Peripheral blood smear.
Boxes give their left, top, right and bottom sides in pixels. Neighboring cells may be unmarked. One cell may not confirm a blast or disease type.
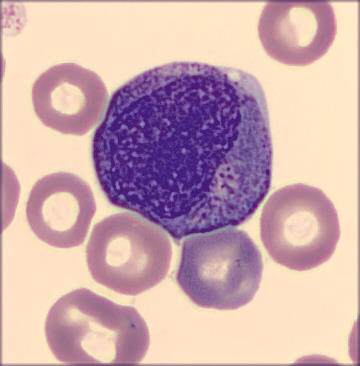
Promyelocyte: left=88, top=59, right=276, bottom=241